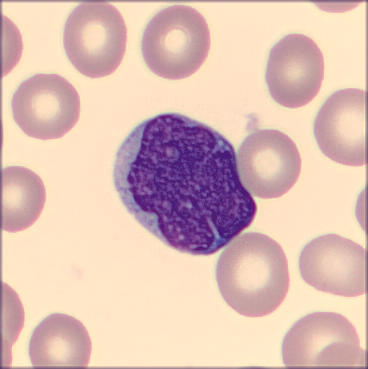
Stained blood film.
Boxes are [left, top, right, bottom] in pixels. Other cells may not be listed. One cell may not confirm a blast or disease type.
Lymphoblast: [111, 108, 254, 256]